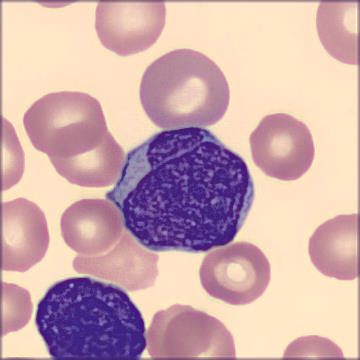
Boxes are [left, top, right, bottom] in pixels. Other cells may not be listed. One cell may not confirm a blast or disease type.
Stained blood film.
Lymphoblast: [25, 268, 129, 360]
Undifferentiated blast: [107, 123, 256, 254]